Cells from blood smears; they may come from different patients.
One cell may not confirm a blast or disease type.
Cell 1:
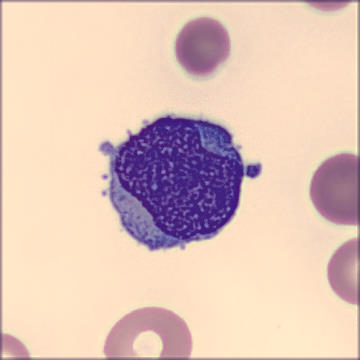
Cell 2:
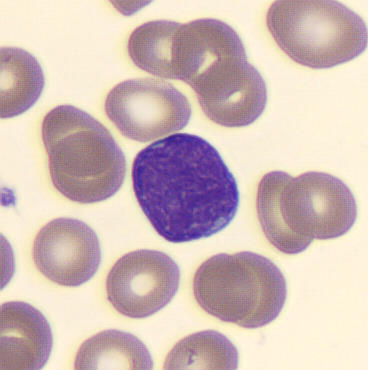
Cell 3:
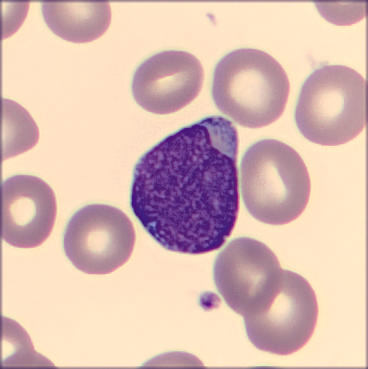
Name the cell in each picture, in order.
Cell 1: undifferentiated blast
Cell 2: lymphoblast
Cell 3: lymphoblast